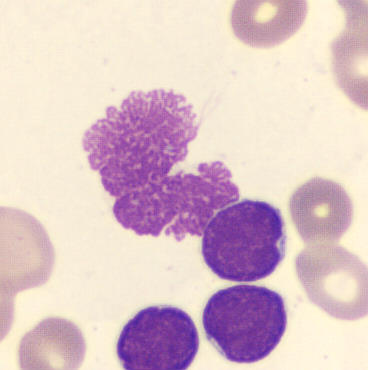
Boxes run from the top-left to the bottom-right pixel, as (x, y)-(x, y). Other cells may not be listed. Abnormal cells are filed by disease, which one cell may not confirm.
Microscope photo of a blood film.
4 cells are marked: chronic lymphocytic leukemia cell (3) and lysed cell (1).
Lysed cell: (82, 87)-(221, 242)
Chronic lymphocytic leukemia cell: (110, 300)-(187, 370)
Chronic lymphocytic leukemia cell: (197, 203)-(284, 275)
Chronic lymphocytic leukemia cell: (216, 280)-(298, 365)